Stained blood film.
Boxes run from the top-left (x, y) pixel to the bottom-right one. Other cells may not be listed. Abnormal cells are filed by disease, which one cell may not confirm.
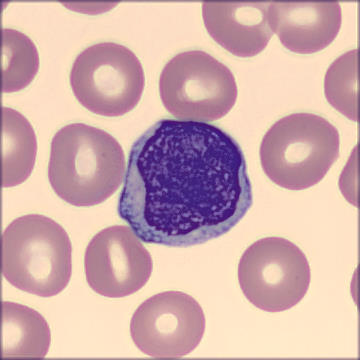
Chronic lymphocytic leukemia cell: (117, 117) to (254, 250)